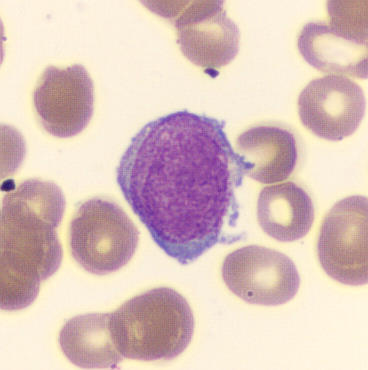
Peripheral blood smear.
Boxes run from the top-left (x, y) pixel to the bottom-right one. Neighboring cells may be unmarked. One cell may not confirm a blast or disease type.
Acute promyelocytic leukemia (AML-M3) cell: (114, 107) to (244, 267)